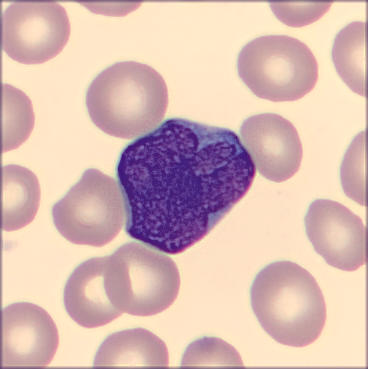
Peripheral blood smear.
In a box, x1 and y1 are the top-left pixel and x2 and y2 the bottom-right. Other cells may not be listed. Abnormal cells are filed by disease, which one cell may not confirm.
x1=112 y1=115 x2=256 y2=257: lymphoblast